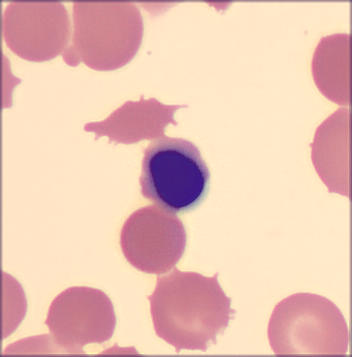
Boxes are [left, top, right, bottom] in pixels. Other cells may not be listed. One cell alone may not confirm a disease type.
Stained blood film.
[137, 135, 212, 213]: erythroblast